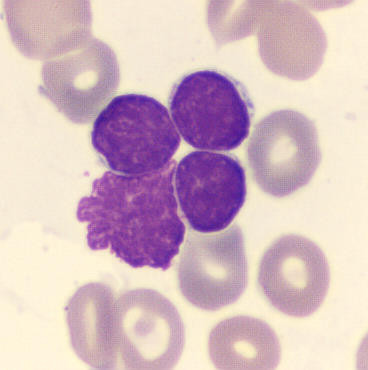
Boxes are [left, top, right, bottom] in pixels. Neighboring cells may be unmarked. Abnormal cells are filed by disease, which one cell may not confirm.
Microscope photo of a blood film.
Follicular lymphoma cell: [89, 91, 178, 176]
Follicular lymphoma cell: [166, 134, 276, 240]
Follicular lymphoma cell: [167, 68, 253, 149]
3 cells are marked: follicular lymphoma cell (3).